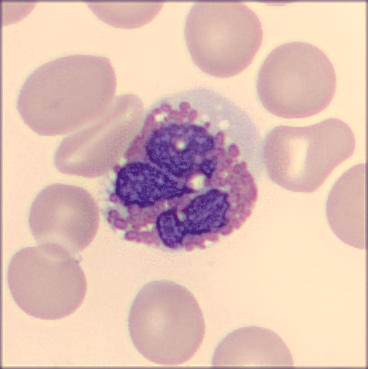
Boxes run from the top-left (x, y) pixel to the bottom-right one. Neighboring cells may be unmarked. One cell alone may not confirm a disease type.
Stained blood film.
Eosinophil: (101, 88) to (258, 253)